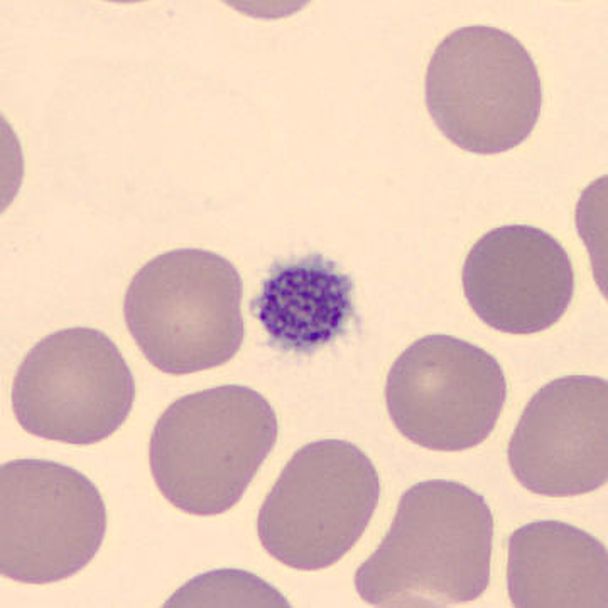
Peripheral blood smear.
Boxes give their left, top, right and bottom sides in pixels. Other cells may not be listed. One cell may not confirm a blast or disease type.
Giant platelet: left=251, top=254, right=358, bottom=355